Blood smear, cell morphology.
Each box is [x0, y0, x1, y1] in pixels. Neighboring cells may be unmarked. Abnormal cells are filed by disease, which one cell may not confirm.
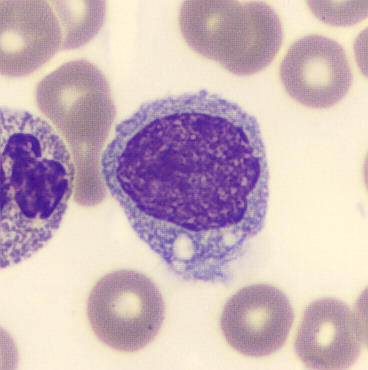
Monocyte: [99, 87, 272, 287]